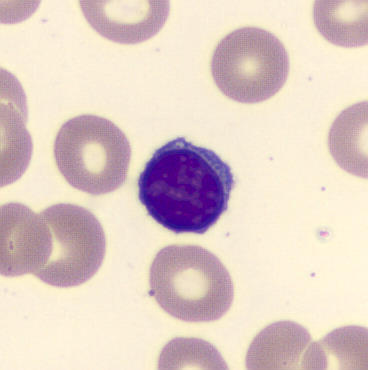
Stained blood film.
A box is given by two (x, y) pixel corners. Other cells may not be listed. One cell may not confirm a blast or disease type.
(136, 134)-(236, 236): lymphocyte